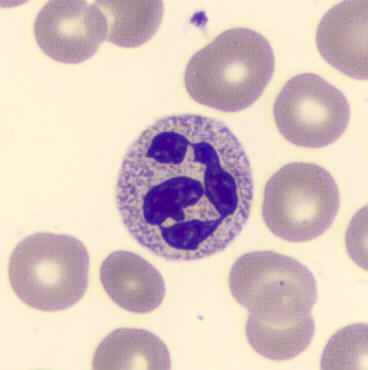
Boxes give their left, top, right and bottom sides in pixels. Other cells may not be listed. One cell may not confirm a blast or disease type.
Microscope photo of a blood film.
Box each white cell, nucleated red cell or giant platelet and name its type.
Neutrophil: left=114, top=112, right=256, bottom=264